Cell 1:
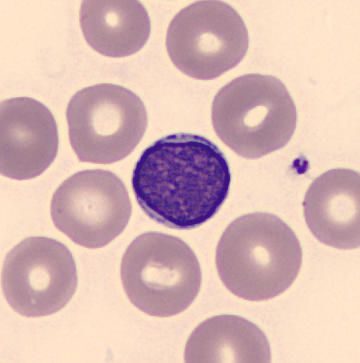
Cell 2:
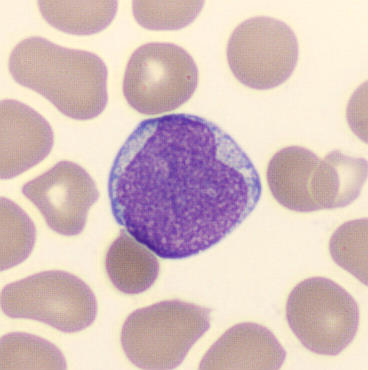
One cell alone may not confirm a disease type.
Separate pictures from peripheral blood smears.
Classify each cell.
Cell 1: chronic lymphocytic leukemia cell
Cell 2: monoblast